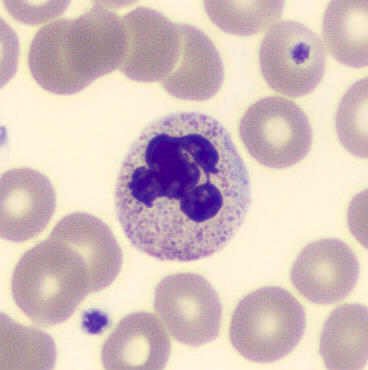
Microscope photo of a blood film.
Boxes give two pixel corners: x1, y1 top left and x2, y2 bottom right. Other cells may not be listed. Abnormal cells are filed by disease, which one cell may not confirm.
x1=112 y1=109 x2=252 y2=264: neutrophil